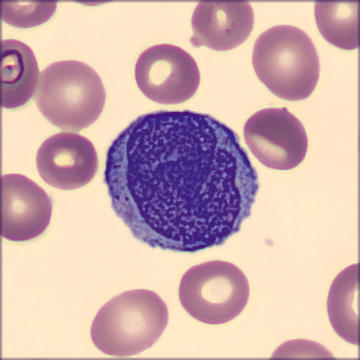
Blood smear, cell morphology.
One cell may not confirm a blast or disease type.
Classified as an acute promyelocytic leukemia (AML-M3) cell.